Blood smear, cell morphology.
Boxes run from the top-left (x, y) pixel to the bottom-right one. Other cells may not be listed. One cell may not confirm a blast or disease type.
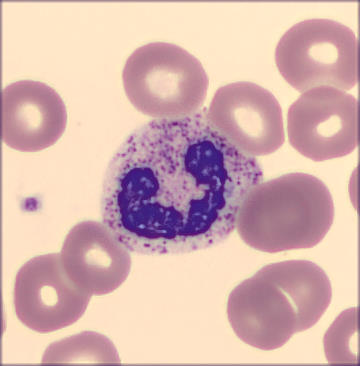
Neutrophil: (98, 113) to (258, 258)